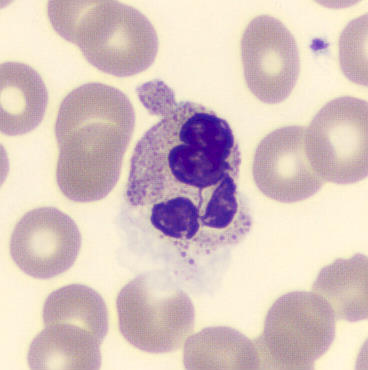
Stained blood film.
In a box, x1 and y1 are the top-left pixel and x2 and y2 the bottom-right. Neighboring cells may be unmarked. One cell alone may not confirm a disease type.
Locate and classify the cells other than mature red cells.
Neutrophil: x1=117 y1=95 x2=253 y2=298